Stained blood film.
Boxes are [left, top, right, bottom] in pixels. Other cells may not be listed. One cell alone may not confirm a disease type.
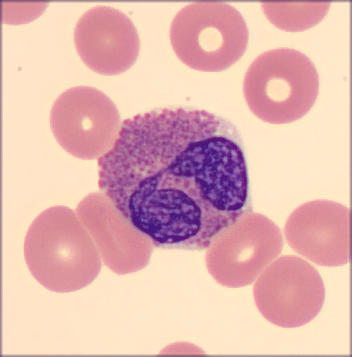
Eosinophil: [97, 102, 251, 250]